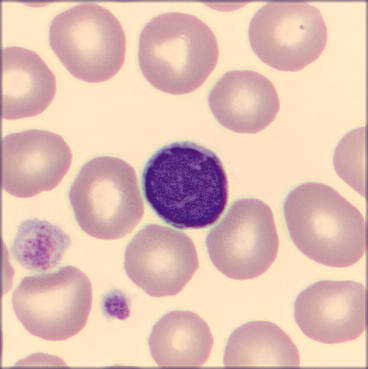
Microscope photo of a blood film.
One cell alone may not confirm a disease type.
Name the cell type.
Lymphocyte.